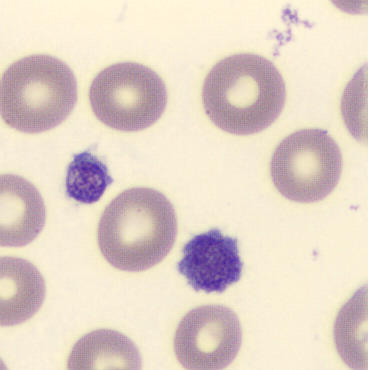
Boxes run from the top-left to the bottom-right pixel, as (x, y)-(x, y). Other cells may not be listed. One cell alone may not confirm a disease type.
Microscope photo of a blood film.
Giant platelet: (174, 229)-(246, 294)